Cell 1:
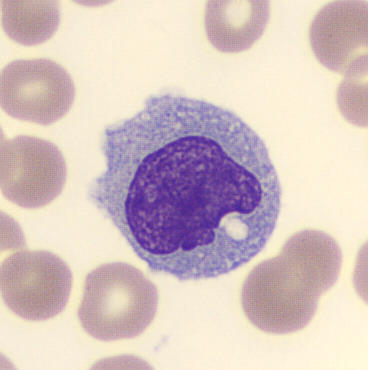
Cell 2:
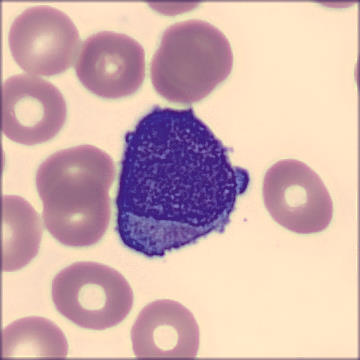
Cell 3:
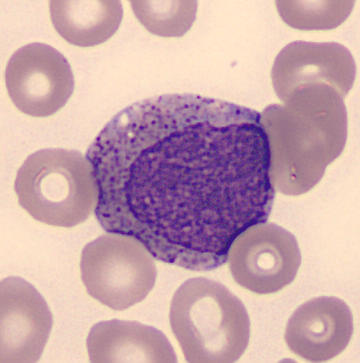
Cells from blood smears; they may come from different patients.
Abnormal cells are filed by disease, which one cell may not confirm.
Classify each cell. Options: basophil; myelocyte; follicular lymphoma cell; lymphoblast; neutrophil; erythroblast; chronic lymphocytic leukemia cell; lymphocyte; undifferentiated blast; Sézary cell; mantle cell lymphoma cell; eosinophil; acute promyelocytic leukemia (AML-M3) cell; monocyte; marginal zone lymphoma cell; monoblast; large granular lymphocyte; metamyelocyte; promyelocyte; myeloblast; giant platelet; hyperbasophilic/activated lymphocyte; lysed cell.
Cell 1: monocyte
Cell 2: acute promyelocytic leukemia (AML-M3) cell
Cell 3: promyelocyte